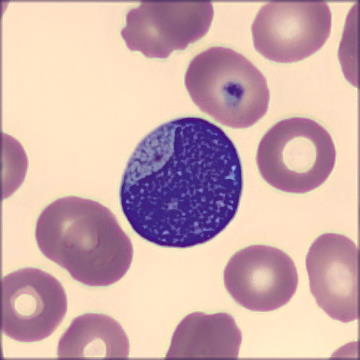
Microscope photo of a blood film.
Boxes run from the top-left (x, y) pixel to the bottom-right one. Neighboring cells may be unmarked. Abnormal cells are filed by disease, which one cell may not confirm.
Myeloblast: (119, 114) to (247, 251)